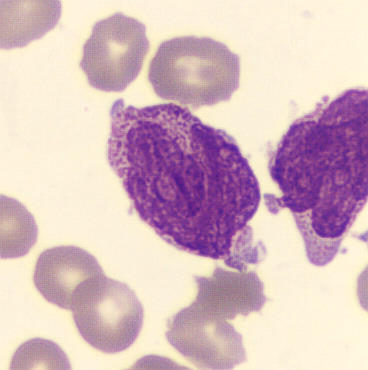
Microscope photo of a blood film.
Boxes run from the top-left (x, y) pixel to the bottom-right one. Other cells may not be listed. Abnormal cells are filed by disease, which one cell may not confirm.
Acute promyelocytic leukemia (AML-M3) cell: (103, 98) to (262, 262)